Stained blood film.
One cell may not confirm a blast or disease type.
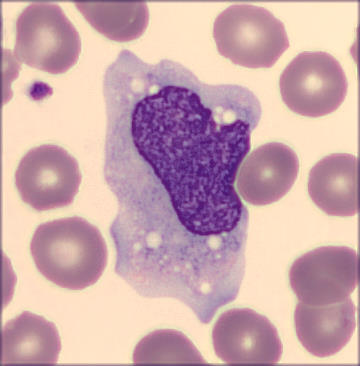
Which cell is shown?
Monocyte.